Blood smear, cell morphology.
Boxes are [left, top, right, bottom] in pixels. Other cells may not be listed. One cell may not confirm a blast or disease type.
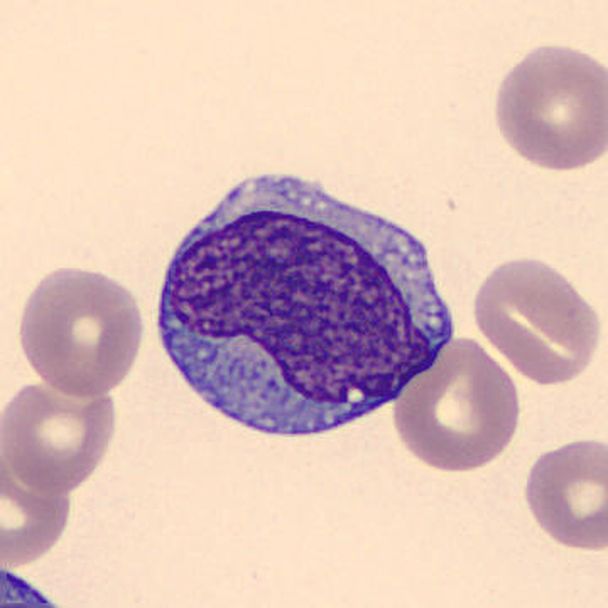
Monoblast: [155, 172, 449, 441]